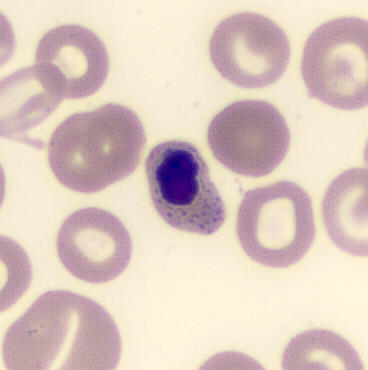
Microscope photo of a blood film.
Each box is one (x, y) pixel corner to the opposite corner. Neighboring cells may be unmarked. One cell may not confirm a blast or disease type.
Erythroblast: (145, 137) to (225, 236)